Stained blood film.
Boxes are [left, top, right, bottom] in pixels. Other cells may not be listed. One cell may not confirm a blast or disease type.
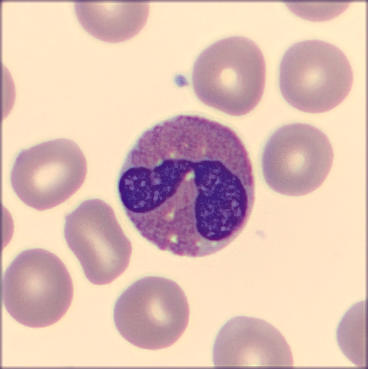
Eosinophil: [115, 113, 256, 261]